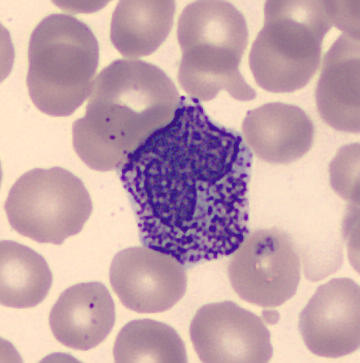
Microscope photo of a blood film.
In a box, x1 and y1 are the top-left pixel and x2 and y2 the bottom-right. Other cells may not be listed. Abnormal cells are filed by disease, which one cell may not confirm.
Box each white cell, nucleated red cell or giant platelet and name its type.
Metamyelocyte: x1=118 y1=100 x2=255 y2=266